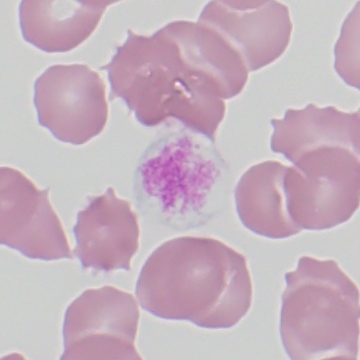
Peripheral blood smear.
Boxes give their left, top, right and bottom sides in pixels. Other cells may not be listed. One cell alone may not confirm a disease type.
Giant platelet: left=131, top=124, right=227, bottom=234